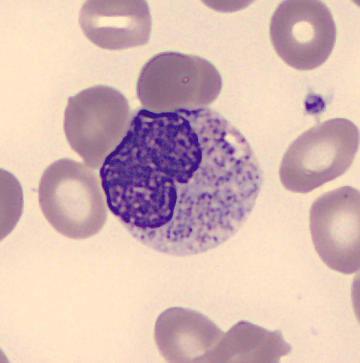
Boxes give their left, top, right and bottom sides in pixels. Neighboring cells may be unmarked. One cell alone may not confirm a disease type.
Microscope photo of a blood film.
Metamyelocyte: left=96, top=97, right=262, bottom=258